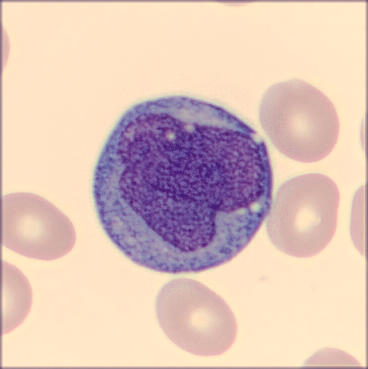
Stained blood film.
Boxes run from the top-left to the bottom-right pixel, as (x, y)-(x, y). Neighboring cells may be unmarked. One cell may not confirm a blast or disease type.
(90, 90)-(273, 279): monoblast